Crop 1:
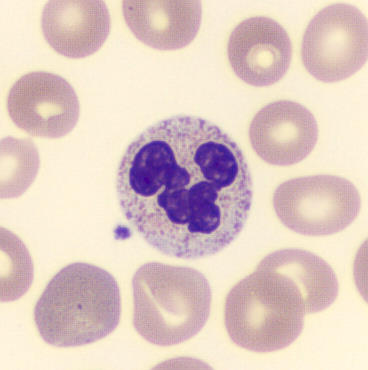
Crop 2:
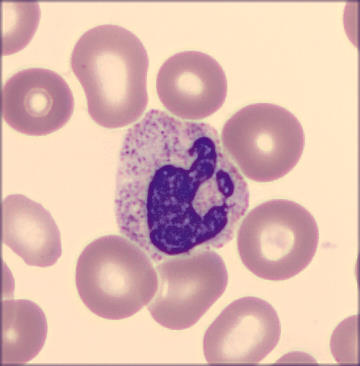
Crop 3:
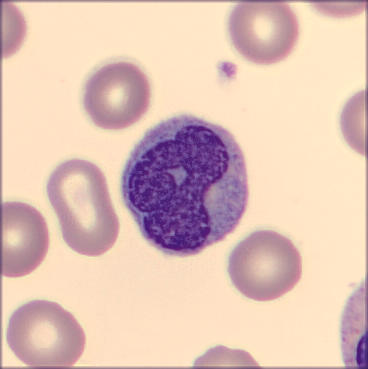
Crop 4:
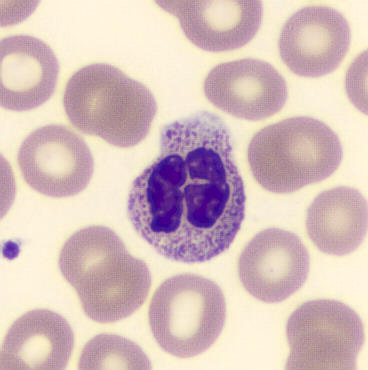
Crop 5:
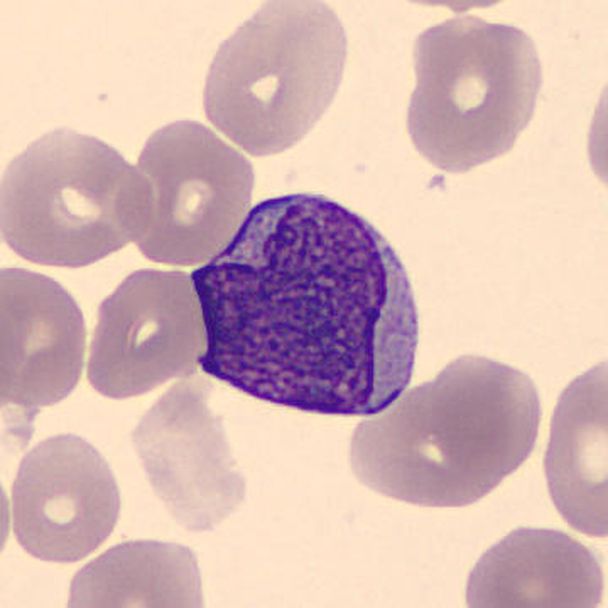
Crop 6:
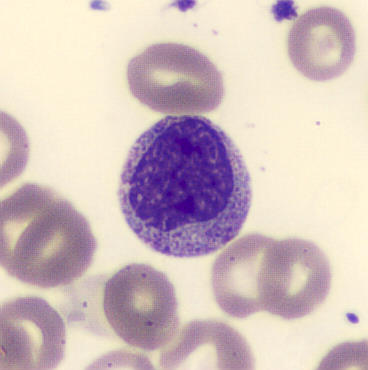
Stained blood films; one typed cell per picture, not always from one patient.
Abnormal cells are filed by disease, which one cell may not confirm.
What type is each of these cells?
Crop 1: neutrophil
Crop 2: neutrophil
Crop 3: monocyte
Crop 4: neutrophil
Crop 5: myeloblast
Crop 6: myelocyte